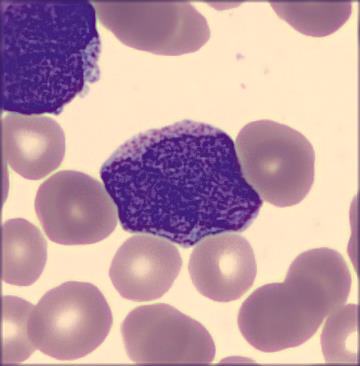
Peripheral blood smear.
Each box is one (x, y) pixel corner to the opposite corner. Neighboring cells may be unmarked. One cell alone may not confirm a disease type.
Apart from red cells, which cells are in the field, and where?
Acute promyelocytic leukemia (AML-M3) cell: (0, 0) to (101, 114)
Acute promyelocytic leukemia (AML-M3) cell: (98, 117) to (258, 250)